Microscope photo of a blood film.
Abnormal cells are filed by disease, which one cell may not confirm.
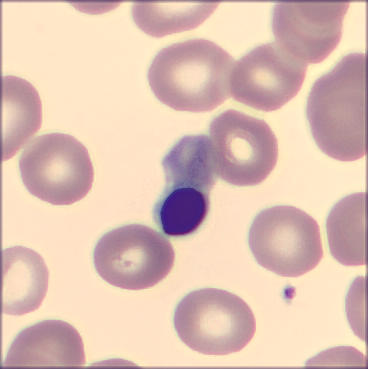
Classified as an erythroblast.